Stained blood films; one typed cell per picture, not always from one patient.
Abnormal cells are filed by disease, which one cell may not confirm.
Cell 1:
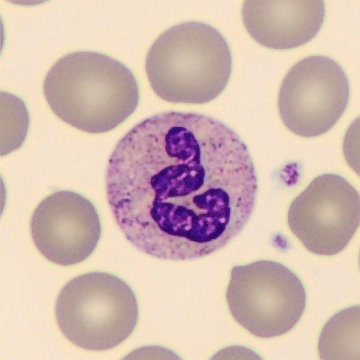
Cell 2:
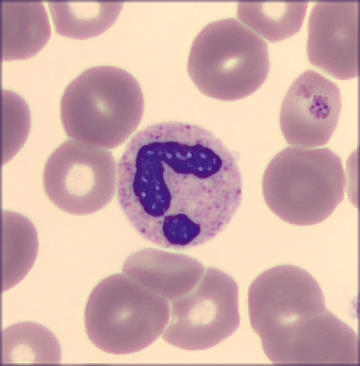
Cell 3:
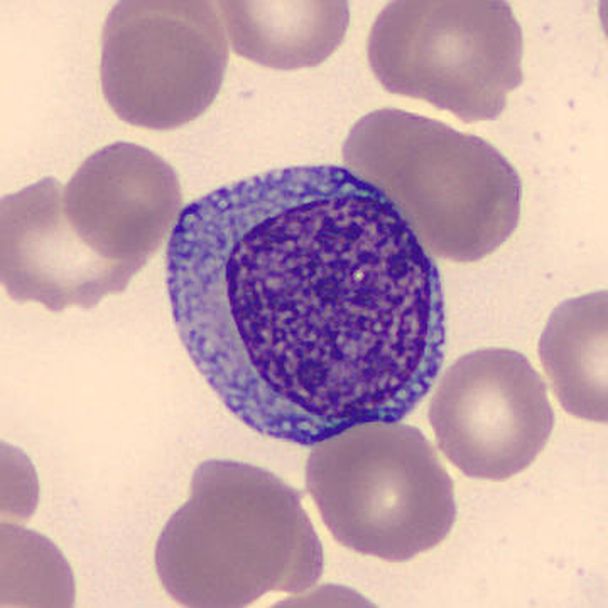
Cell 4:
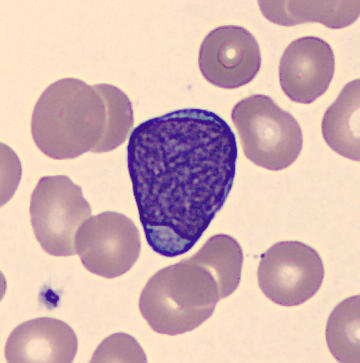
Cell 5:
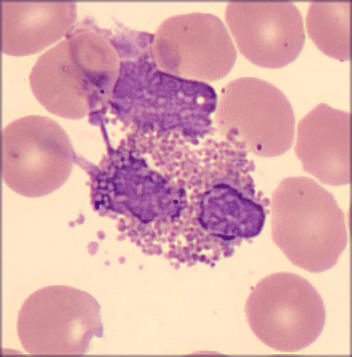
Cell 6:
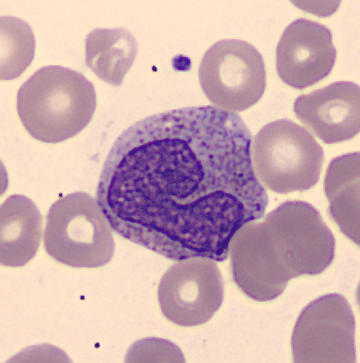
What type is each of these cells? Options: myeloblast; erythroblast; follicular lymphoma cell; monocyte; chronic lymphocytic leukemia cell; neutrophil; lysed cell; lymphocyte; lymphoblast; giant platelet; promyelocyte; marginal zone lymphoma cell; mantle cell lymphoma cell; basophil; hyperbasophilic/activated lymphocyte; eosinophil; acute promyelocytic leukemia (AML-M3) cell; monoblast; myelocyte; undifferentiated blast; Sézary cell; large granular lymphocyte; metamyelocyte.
Cell 1: neutrophil
Cell 2: neutrophil
Cell 3: monoblast
Cell 4: lymphoblast
Cell 5: eosinophil
Cell 6: metamyelocyte